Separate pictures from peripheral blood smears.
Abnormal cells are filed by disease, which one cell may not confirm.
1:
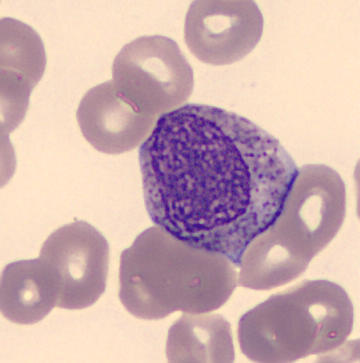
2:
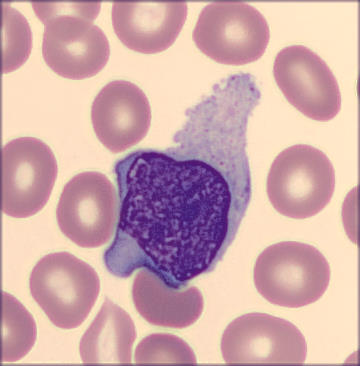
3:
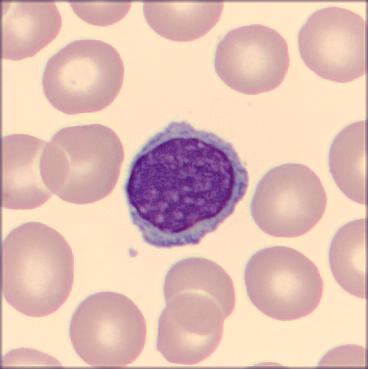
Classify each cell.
1: myelocyte
2: hyperbasophilic/activated lymphocyte
3: lymphocyte